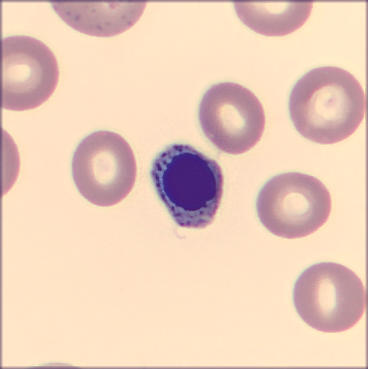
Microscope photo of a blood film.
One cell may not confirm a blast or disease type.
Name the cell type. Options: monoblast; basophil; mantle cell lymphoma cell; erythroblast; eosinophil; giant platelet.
This is an erythroblast.